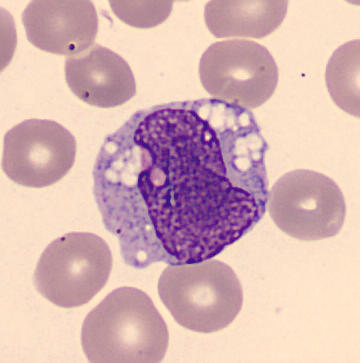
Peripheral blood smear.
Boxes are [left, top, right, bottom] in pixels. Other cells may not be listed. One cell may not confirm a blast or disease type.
[91, 97, 264, 270]: monoblast